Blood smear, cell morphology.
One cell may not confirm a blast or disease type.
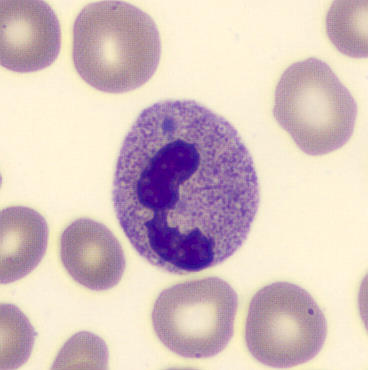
Neutrophil.